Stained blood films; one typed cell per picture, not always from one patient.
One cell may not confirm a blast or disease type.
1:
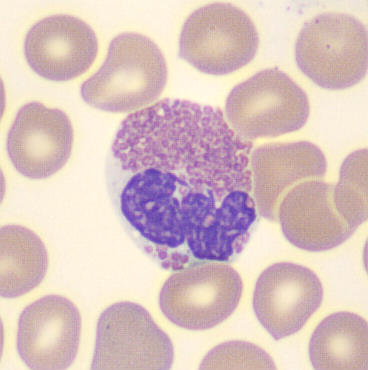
Eosinophil.
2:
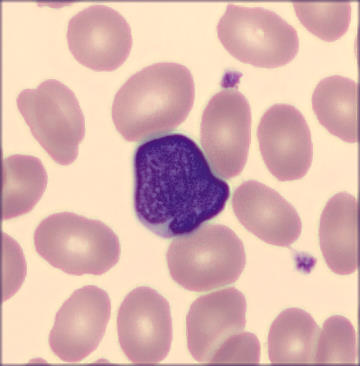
Lymphoblast.